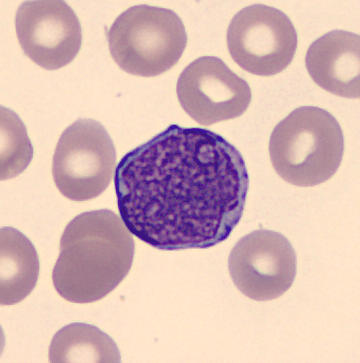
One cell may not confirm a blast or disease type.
Microscope photo of a blood film.
The cell is a lymphoblast.